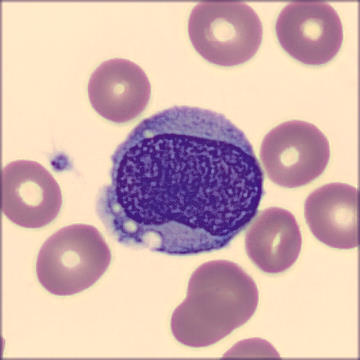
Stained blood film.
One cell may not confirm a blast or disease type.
Cell type: acute promyelocytic leukemia (AML-M3) cell.